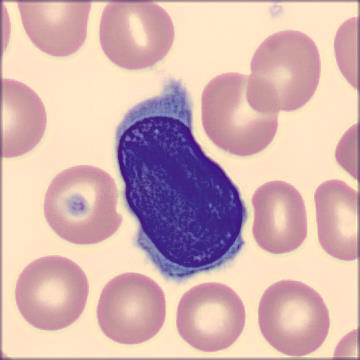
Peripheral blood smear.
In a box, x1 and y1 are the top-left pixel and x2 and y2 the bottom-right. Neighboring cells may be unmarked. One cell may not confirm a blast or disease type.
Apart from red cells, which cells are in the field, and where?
Sézary cell: x1=114 y1=81 x2=248 y2=282